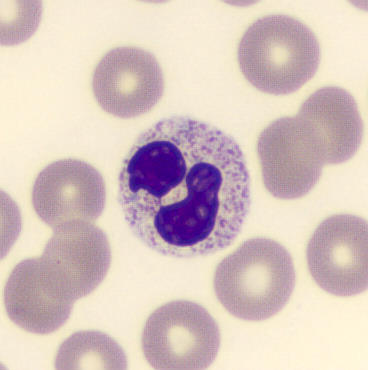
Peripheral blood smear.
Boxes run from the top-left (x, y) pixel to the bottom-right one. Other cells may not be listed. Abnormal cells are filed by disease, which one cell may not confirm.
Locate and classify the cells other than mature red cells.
Neutrophil: (115, 115) to (253, 261)